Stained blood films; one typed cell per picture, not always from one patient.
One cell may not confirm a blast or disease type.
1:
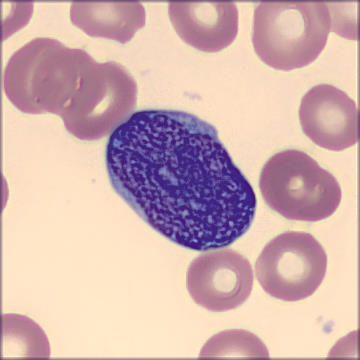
Undifferentiated blast.
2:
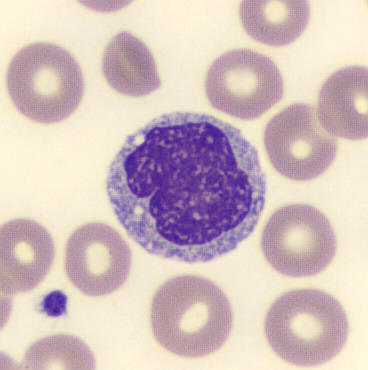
Monocyte.
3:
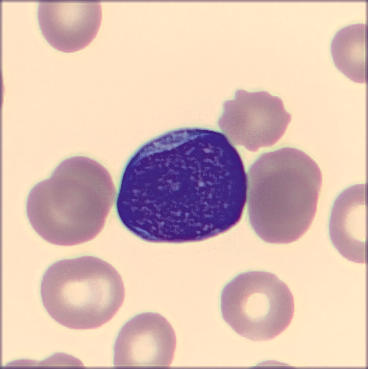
Lymphoblast.
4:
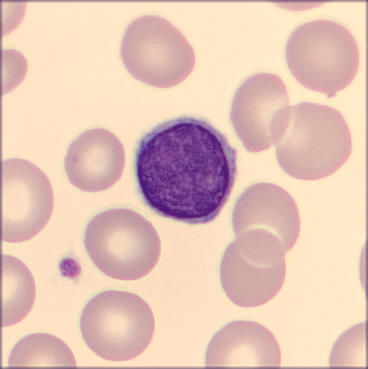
Marginal zone lymphoma cell.